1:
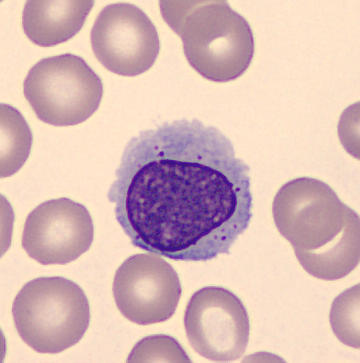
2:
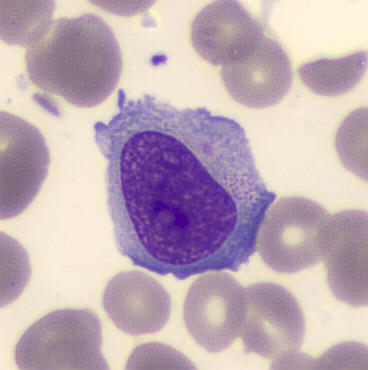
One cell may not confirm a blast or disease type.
Separate pictures from peripheral blood smears.
1: large granular lymphocyte
2: hyperbasophilic/activated lymphocyte